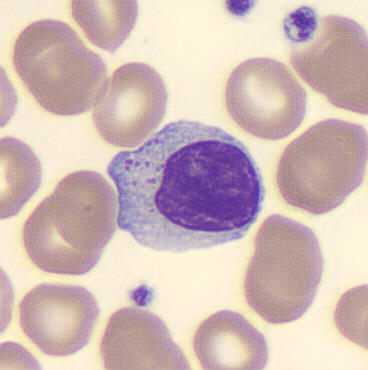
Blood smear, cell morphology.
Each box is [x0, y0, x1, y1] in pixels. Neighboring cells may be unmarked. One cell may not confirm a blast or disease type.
Large granular lymphocyte: [105, 117, 268, 256]